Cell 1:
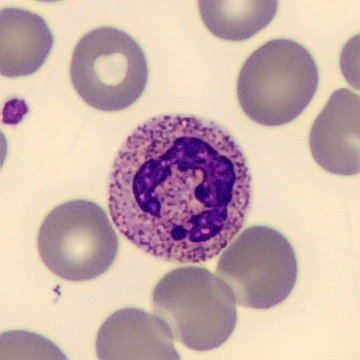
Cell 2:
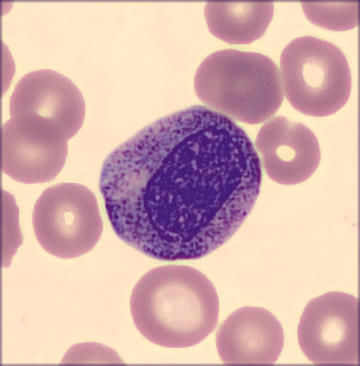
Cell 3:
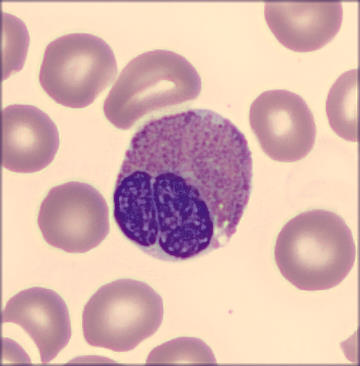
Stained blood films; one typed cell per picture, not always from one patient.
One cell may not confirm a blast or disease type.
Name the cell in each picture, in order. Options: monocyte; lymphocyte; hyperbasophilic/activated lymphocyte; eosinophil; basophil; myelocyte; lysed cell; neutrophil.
Cell 1: neutrophil
Cell 2: myelocyte
Cell 3: eosinophil